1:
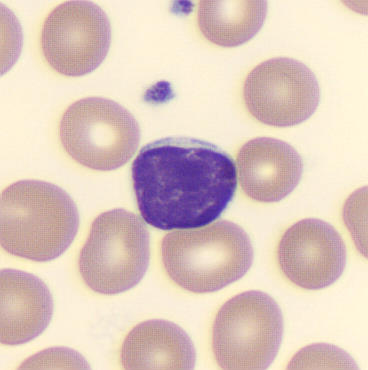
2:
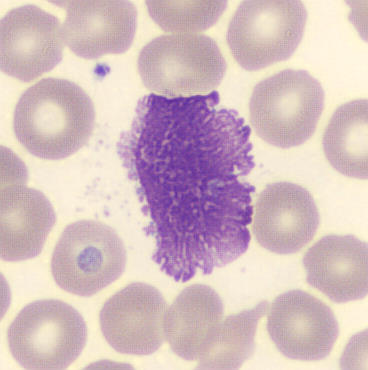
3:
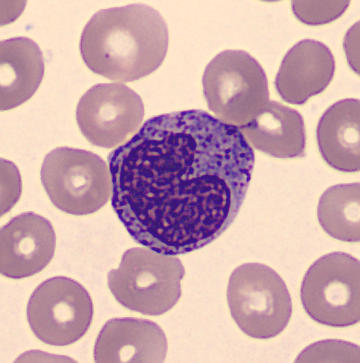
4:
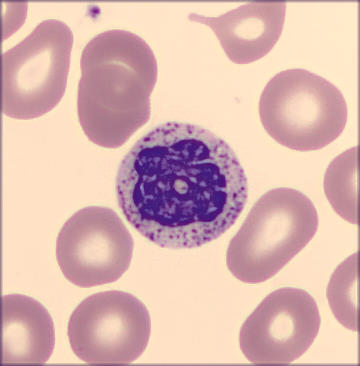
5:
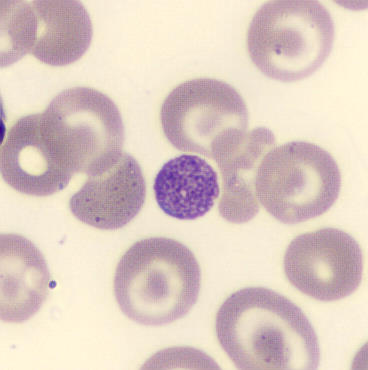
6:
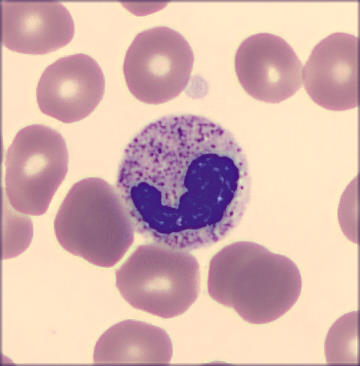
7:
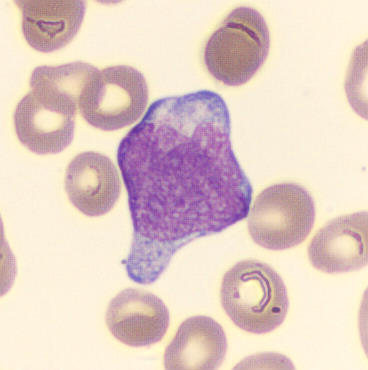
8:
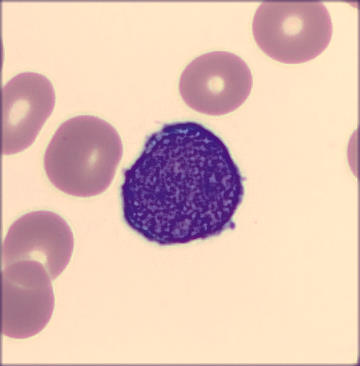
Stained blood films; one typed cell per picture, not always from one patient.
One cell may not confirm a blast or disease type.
1: chronic lymphocytic leukemia cell
2: lysed cell
3: metamyelocyte
4: neutrophil
5: giant platelet
6: neutrophil
7: acute promyelocytic leukemia (AML-M3) cell
8: lymphoblast